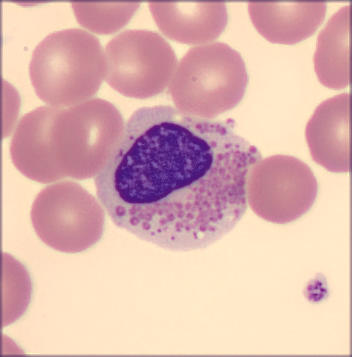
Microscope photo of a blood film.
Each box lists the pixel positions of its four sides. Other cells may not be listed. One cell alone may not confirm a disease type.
Eosinophil: left=94, top=104, right=251, bottom=253